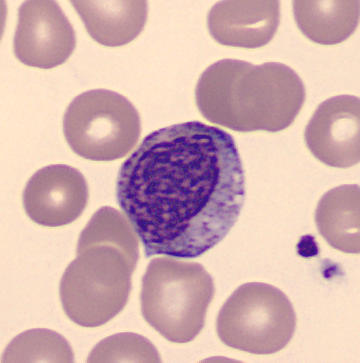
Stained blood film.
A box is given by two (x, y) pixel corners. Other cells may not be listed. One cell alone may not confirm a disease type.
(114, 119)-(247, 259): myelocyte